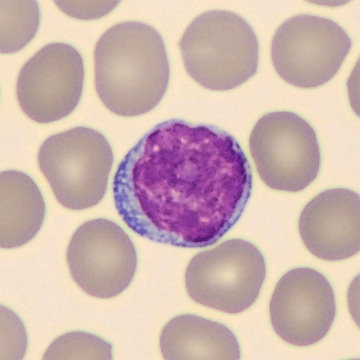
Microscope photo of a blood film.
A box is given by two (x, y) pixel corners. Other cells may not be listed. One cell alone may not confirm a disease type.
(110, 116)-(254, 252): chronic lymphocytic leukemia cell